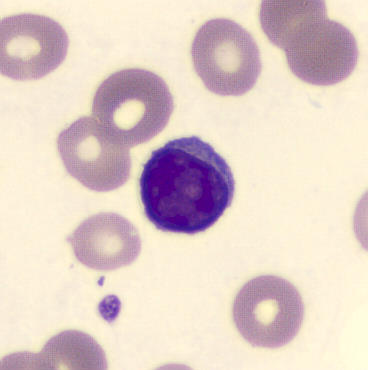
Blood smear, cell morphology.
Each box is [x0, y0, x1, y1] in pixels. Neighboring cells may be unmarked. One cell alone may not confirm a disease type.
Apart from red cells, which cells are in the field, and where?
Lymphocyte: [137, 133, 238, 237]